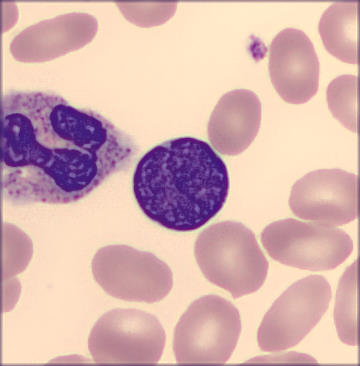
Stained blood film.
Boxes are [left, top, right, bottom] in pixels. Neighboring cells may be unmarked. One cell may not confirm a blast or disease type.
[0, 86, 133, 207]: neutrophil
[130, 133, 230, 232]: lymphoblast